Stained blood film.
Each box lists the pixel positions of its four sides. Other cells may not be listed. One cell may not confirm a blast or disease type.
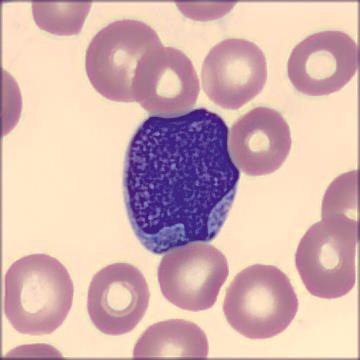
Myeloblast: left=121, top=106, right=242, bottom=256